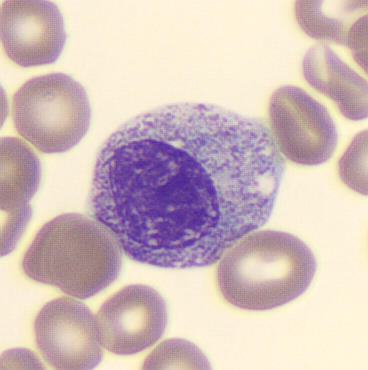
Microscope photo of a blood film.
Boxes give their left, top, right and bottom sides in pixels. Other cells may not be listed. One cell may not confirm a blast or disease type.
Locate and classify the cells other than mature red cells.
Myelocyte: left=86, top=95, right=289, bottom=273